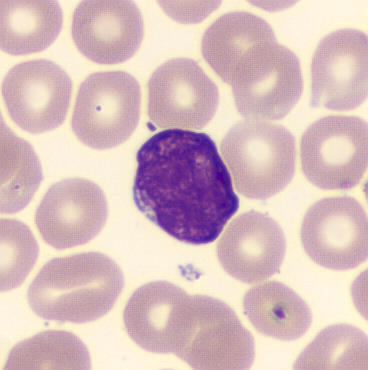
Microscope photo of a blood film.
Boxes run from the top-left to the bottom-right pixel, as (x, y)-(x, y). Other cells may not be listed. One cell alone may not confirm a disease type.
(129, 126)-(240, 245): follicular lymphoma cell